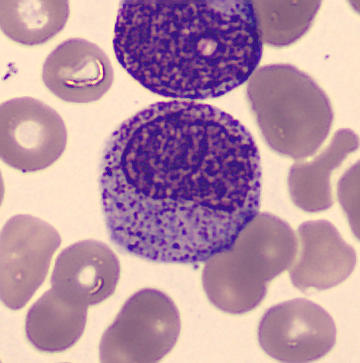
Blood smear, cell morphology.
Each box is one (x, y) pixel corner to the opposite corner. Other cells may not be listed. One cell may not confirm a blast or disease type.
Myelocyte: (95, 98) to (263, 267)